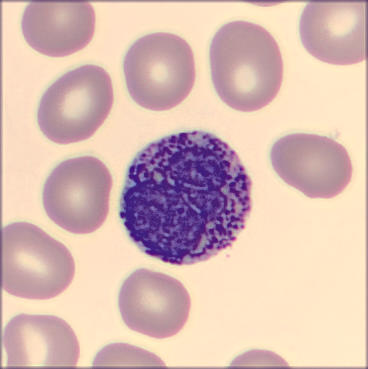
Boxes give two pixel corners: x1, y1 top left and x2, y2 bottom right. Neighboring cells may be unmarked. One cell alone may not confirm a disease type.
Microscope photo of a blood film.
x1=116 y1=125 x2=253 y2=268: basophil